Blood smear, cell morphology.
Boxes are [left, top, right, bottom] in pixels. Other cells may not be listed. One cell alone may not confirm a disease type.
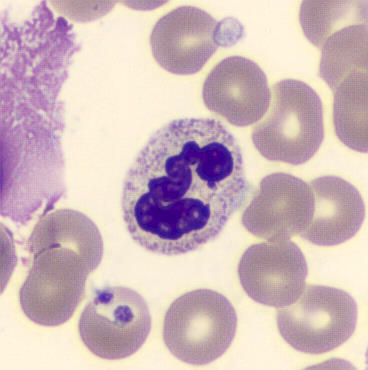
[120, 116, 250, 258]: neutrophil